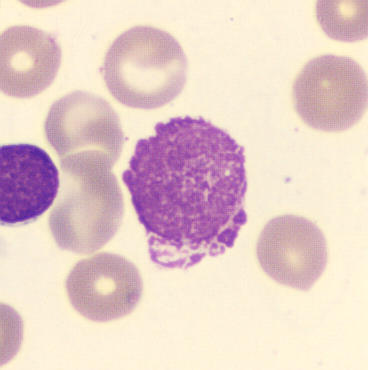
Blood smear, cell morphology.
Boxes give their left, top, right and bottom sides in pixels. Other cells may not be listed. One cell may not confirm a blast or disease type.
Lysed cell: left=123, top=116, right=251, bottom=269